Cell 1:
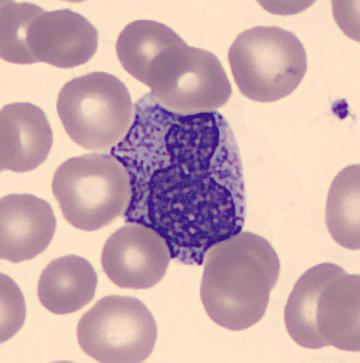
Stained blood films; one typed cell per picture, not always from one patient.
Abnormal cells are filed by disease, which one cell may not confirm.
Metamyelocyte.
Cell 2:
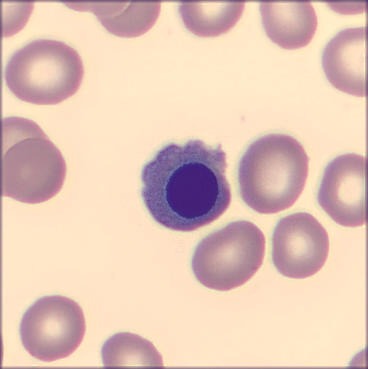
Erythroblast.
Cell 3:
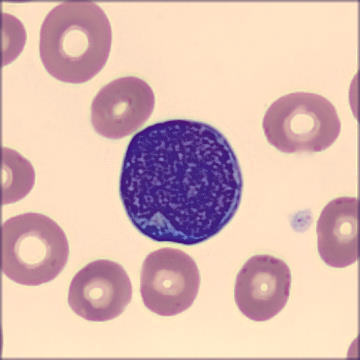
Lymphoblast.
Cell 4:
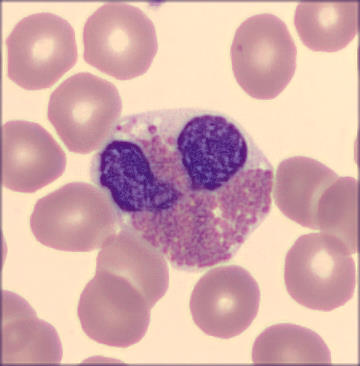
Eosinophil.
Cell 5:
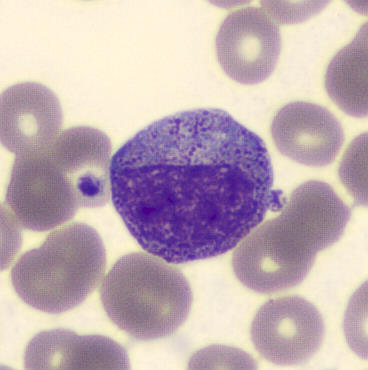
Promyelocyte.
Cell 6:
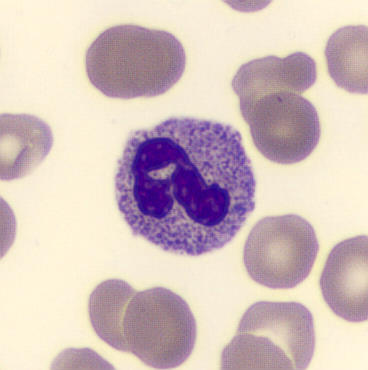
Neutrophil.